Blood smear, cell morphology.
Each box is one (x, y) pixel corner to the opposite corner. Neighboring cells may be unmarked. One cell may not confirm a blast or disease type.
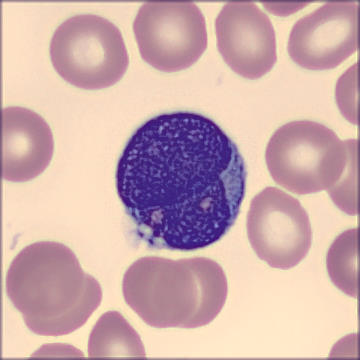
(114, 107) to (250, 253): myeloblast